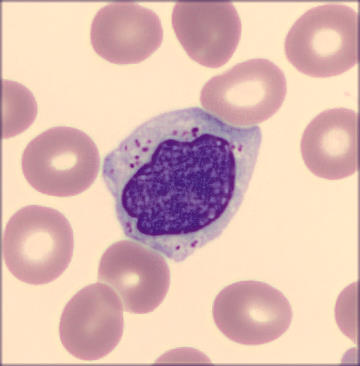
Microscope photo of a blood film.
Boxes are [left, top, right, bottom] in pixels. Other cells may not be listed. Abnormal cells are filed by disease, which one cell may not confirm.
Large granular lymphocyte: [101, 106, 259, 263]